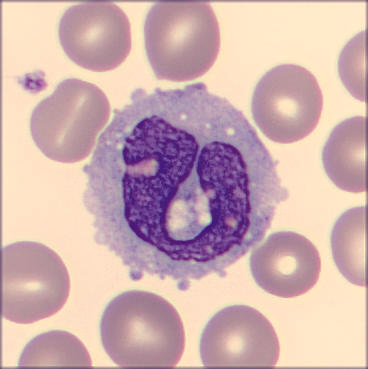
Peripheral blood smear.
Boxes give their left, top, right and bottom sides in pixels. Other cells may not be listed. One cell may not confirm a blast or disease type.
Monocyte: left=82, top=83, right=280, bottom=283